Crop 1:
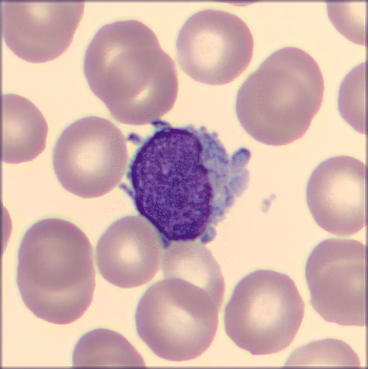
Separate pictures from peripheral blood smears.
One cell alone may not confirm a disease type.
Lymphocyte.
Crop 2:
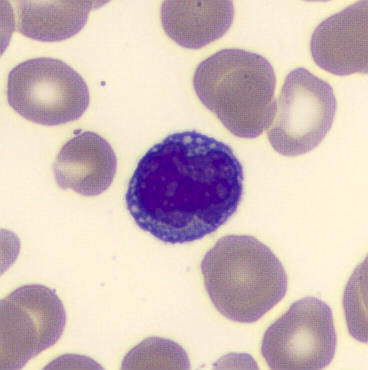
Lymphocyte.
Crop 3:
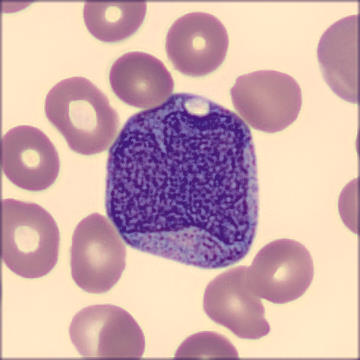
Acute promyelocytic leukemia (AML-M3) cell.